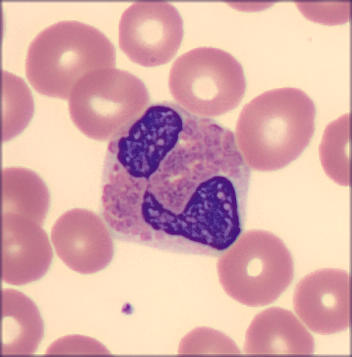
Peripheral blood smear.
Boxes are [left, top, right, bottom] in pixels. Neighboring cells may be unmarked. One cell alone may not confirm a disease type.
[98, 102, 250, 258]: eosinophil